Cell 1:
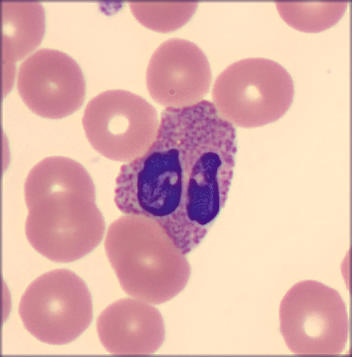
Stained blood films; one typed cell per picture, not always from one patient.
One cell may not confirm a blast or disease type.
Eosinophil.
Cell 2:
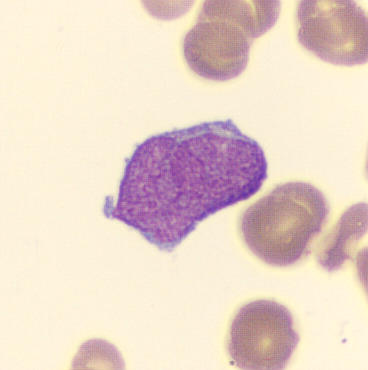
Acute promyelocytic leukemia (AML-M3) cell.
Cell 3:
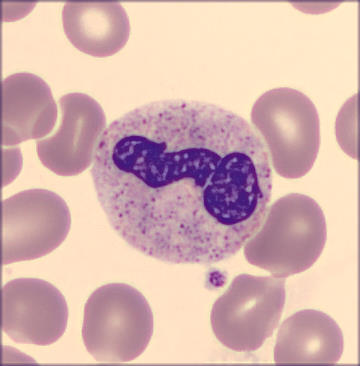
Neutrophil.